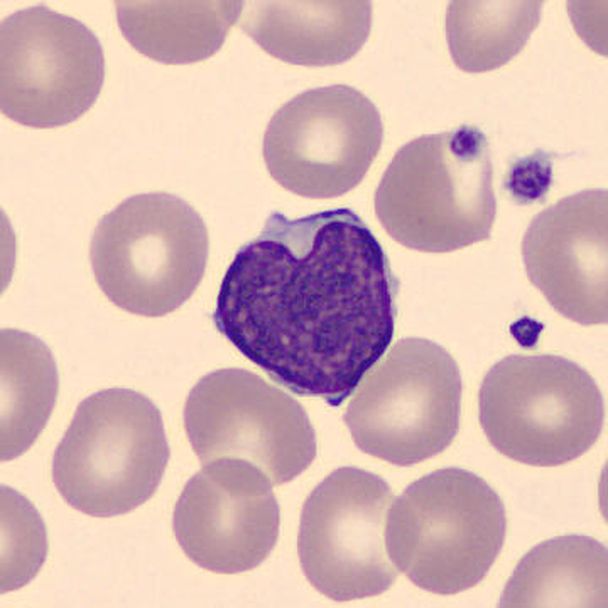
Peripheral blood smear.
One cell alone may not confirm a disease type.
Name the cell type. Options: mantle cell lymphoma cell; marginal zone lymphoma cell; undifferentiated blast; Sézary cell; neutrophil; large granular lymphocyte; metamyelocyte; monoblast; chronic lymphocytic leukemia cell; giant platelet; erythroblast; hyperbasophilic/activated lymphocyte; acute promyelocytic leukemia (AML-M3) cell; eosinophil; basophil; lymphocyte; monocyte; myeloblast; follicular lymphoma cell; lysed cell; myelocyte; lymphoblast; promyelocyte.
The cell is a follicular lymphoma cell.